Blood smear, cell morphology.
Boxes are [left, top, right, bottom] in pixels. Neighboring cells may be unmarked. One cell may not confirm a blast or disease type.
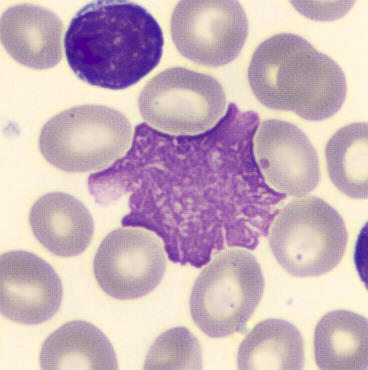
[91, 105, 288, 271]: lysed cell